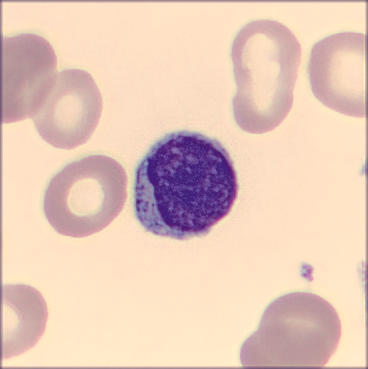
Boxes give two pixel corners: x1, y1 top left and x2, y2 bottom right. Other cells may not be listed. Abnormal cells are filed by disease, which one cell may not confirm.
Stained blood film.
x1=131 y1=127 x2=238 y2=241: large granular lymphocyte